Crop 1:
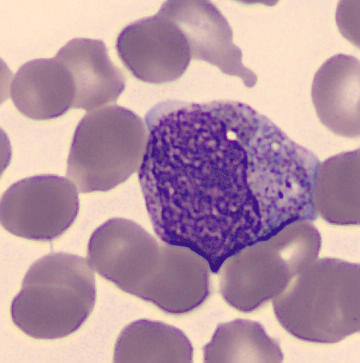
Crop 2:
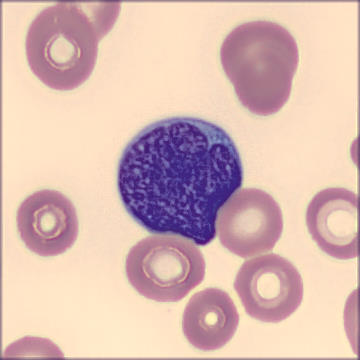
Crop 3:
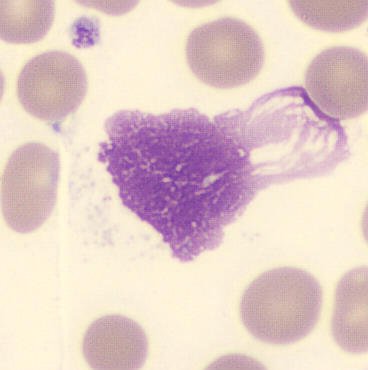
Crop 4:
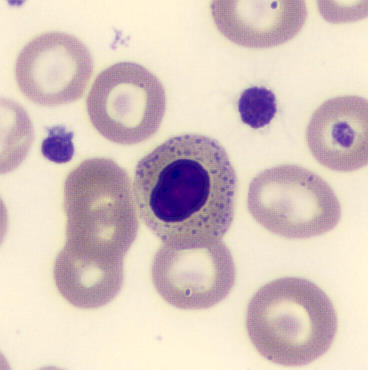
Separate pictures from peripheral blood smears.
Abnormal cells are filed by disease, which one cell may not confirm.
Crop 1: myelocyte
Crop 2: undifferentiated blast
Crop 3: lysed cell
Crop 4: erythroblast